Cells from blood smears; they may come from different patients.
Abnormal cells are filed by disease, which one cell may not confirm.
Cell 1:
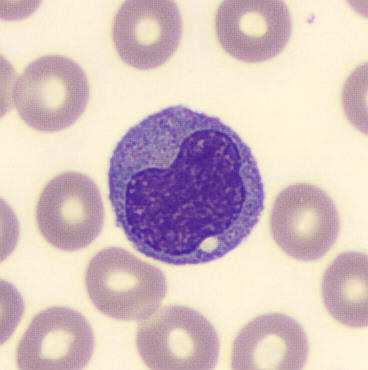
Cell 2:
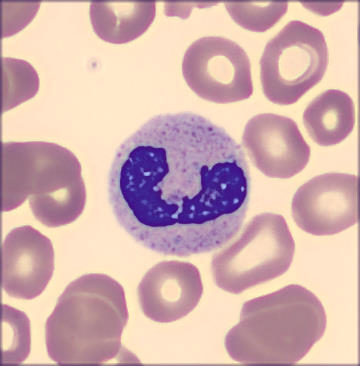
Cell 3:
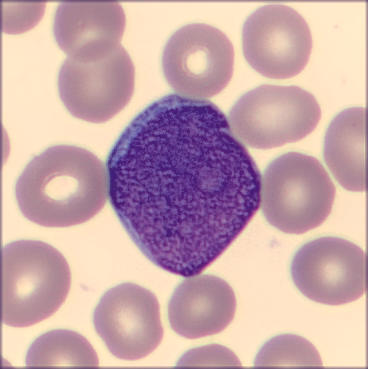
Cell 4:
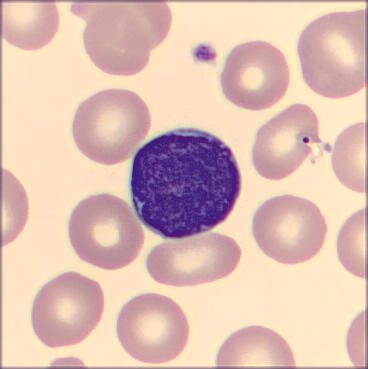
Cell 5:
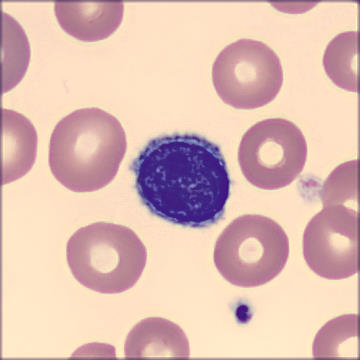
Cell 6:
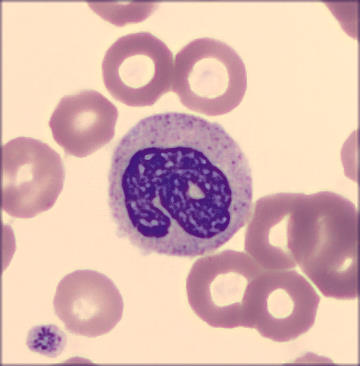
Cell 1: monocyte
Cell 2: neutrophil
Cell 3: myeloblast
Cell 4: lymphoblast
Cell 5: chronic lymphocytic leukemia cell
Cell 6: neutrophil